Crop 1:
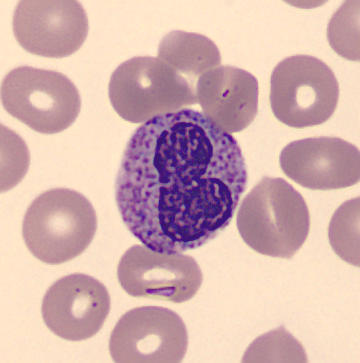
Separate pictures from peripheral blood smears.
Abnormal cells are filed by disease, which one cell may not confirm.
Metamyelocyte.
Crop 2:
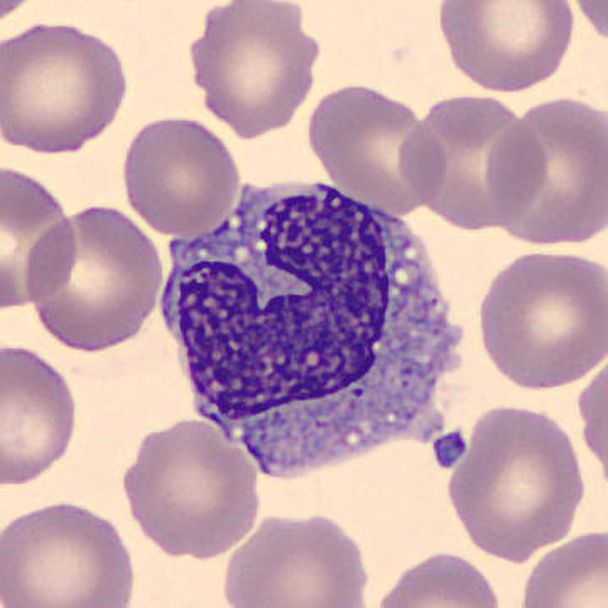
Monocyte.
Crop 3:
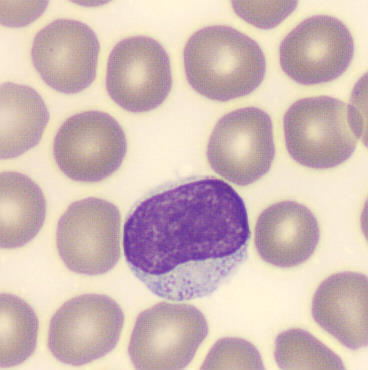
Large granular lymphocyte.
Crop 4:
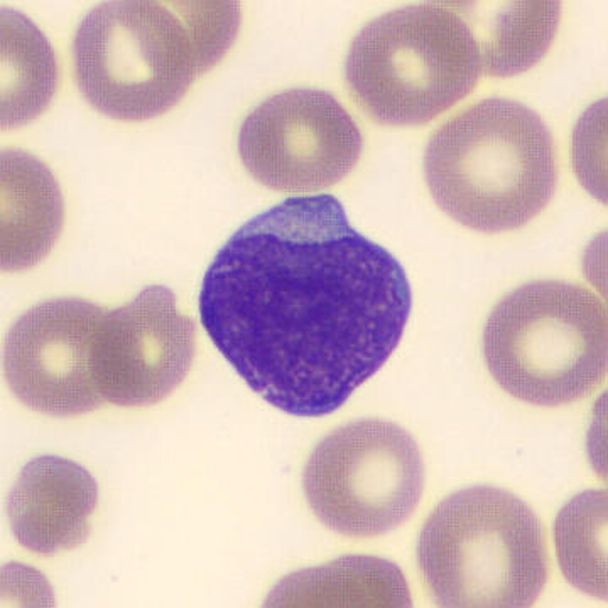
Undifferentiated blast.